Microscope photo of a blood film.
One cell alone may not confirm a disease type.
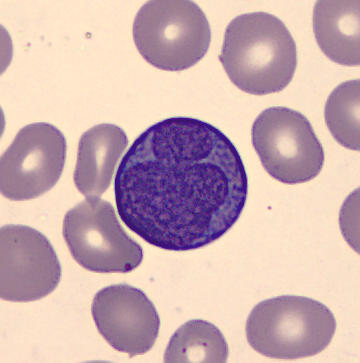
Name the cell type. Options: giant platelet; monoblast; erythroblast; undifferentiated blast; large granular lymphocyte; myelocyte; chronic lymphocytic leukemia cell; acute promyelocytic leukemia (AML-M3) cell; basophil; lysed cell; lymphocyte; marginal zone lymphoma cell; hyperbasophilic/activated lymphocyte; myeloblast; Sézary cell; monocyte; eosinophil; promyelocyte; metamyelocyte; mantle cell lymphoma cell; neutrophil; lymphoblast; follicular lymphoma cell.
The cell is a myeloblast.